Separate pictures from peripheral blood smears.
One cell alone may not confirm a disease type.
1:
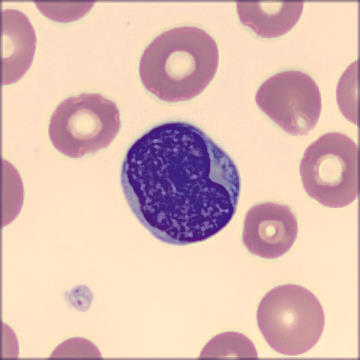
Lymphoblast.
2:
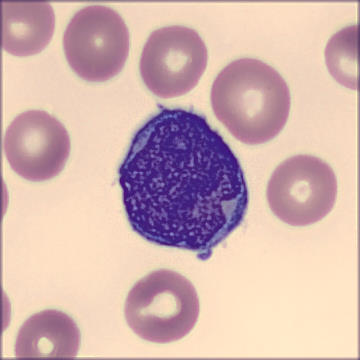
Undifferentiated blast.